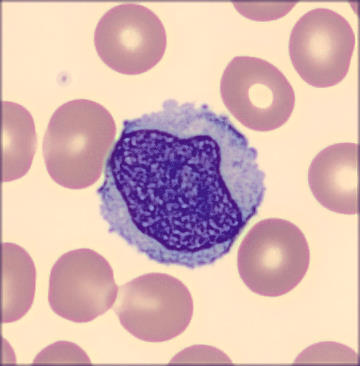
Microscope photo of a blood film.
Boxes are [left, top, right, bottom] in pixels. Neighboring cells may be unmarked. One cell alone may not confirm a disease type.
[95, 99, 265, 270]: marginal zone lymphoma cell